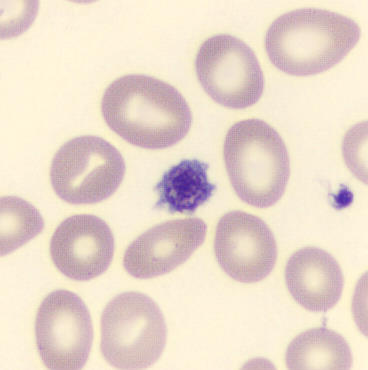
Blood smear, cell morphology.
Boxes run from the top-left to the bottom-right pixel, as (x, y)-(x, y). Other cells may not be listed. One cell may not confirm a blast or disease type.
Giant platelet: (147, 145)-(217, 215)